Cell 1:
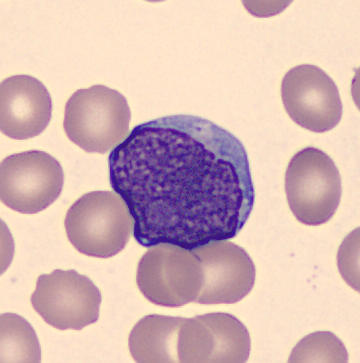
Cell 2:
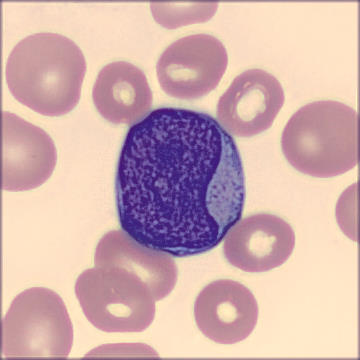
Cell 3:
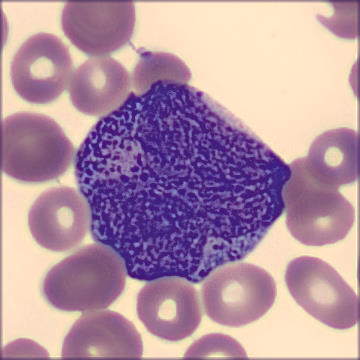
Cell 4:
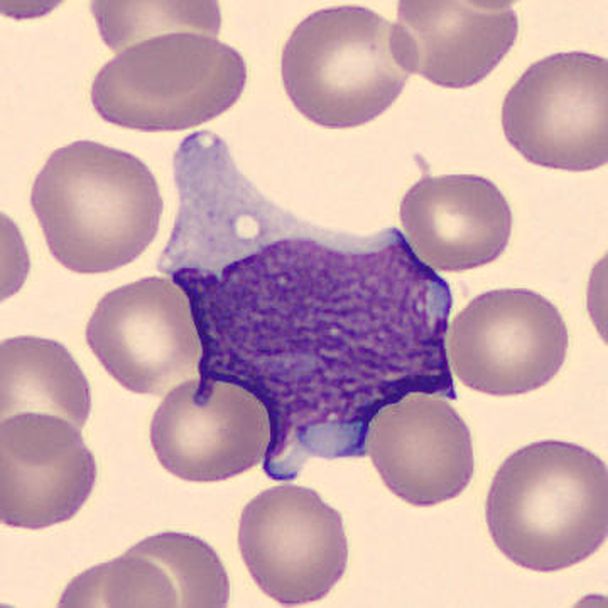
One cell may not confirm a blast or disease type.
Cells from blood smears; they may come from different patients.
Cell 1: lymphoblast
Cell 2: myeloblast
Cell 3: acute promyelocytic leukemia (AML-M3) cell
Cell 4: myeloblast